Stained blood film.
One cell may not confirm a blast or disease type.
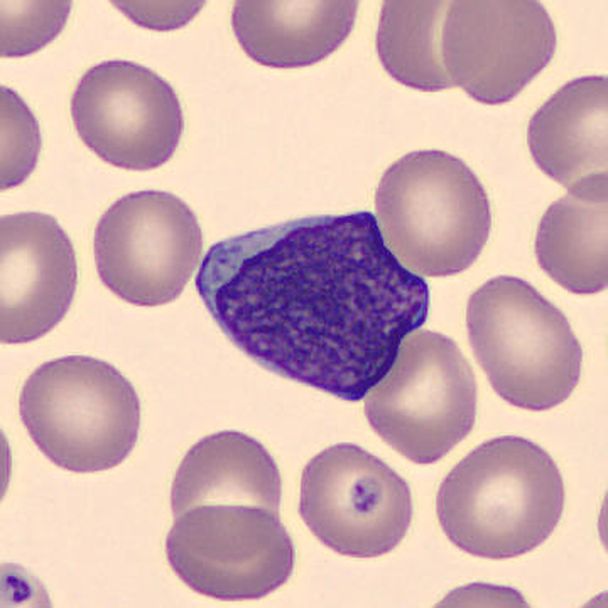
Undifferentiated blast.